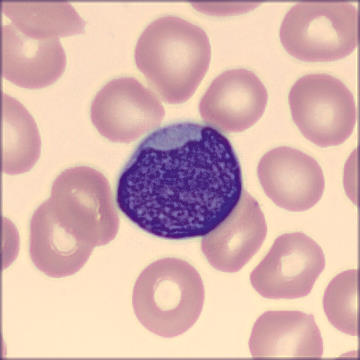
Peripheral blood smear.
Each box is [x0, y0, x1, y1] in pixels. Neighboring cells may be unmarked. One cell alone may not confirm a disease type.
Undifferentiated blast: [114, 120, 245, 241]